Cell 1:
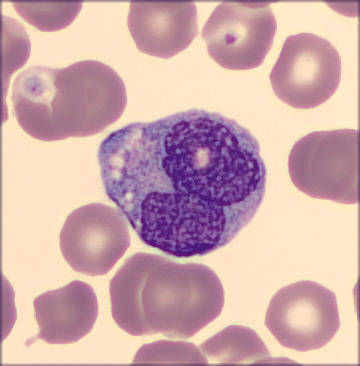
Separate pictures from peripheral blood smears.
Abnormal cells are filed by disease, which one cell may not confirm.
Monocyte.
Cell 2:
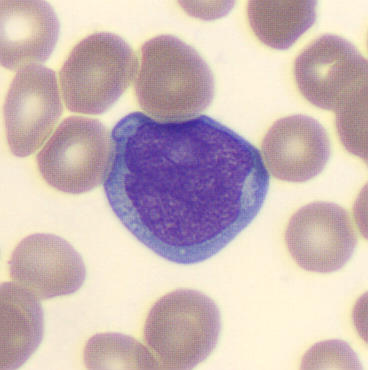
Undifferentiated blast.